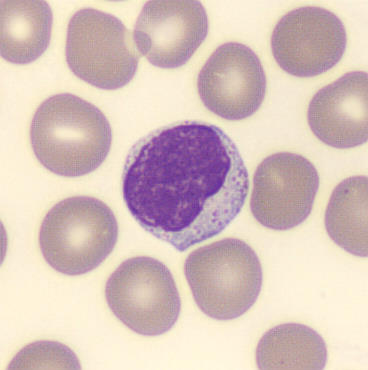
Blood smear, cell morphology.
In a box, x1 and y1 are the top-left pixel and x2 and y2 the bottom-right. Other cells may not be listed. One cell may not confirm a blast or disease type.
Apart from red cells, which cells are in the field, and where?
Large granular lymphocyte: x1=119 y1=118 x2=251 y2=253